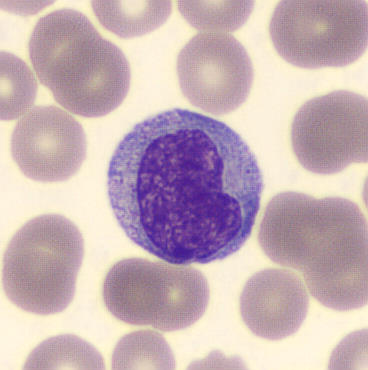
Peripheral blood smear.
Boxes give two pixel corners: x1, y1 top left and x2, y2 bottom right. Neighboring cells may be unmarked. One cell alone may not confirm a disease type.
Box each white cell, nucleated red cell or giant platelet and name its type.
Hyperbasophilic/activated lymphocyte: x1=104 y1=106 x2=264 y2=265